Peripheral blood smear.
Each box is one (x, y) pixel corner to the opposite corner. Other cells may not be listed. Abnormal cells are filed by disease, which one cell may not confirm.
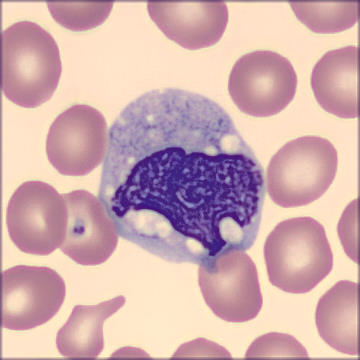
Monocyte: (97, 85) to (268, 270)